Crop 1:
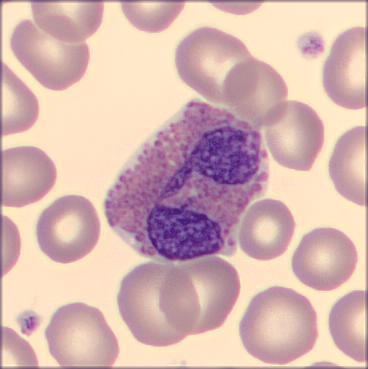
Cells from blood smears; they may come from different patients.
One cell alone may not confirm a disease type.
Eosinophil.
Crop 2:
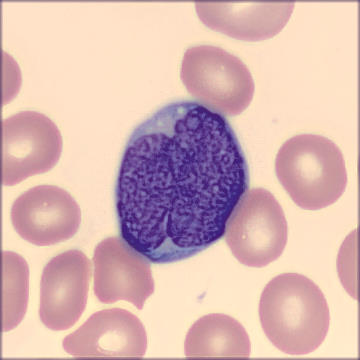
Undifferentiated blast.